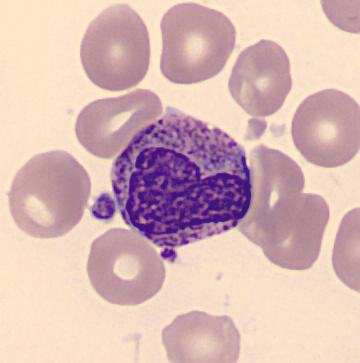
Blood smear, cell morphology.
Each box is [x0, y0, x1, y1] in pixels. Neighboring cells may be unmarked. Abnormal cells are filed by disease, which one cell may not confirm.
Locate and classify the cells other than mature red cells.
Metamyelocyte: [109, 105, 252, 248]